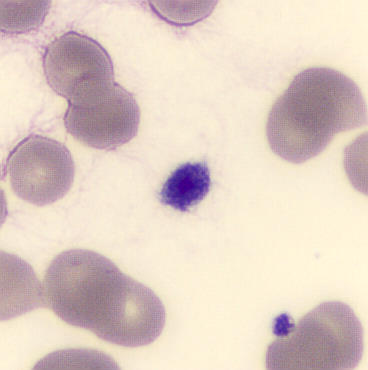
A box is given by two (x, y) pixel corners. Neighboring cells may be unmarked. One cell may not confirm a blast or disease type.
Peripheral blood smear.
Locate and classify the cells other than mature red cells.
Giant platelet: (155, 160)-(213, 214)